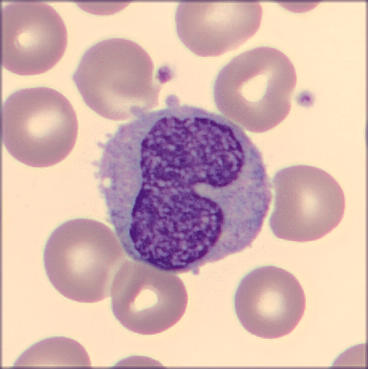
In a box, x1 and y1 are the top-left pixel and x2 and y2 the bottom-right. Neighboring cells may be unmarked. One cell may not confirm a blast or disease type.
Blood smear, cell morphology.
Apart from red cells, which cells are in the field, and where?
Monocyte: x1=95 y1=101 x2=271 y2=275